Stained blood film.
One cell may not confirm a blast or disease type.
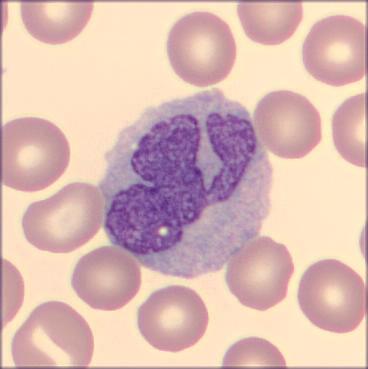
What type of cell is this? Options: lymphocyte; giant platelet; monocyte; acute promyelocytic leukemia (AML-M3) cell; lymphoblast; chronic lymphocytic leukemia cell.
The cell is a monocyte.